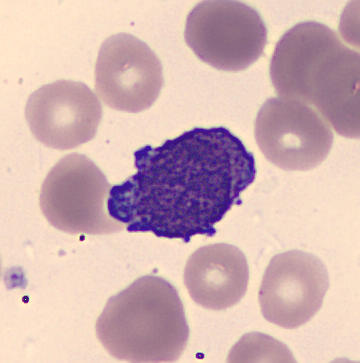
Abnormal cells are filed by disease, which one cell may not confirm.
Stained blood film.
Classified as an acute promyelocytic leukemia (AML-M3) cell.